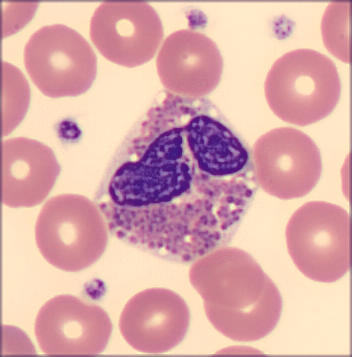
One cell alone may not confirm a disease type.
Stained blood film.
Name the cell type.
Eosinophil.